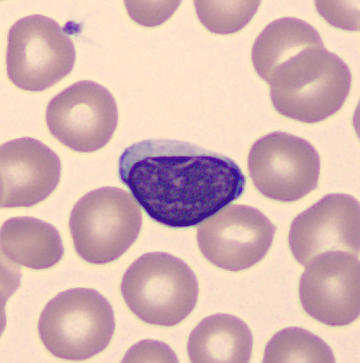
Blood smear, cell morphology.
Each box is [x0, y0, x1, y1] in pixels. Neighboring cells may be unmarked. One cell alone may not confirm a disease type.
[118, 134, 245, 229]: chronic lymphocytic leukemia cell